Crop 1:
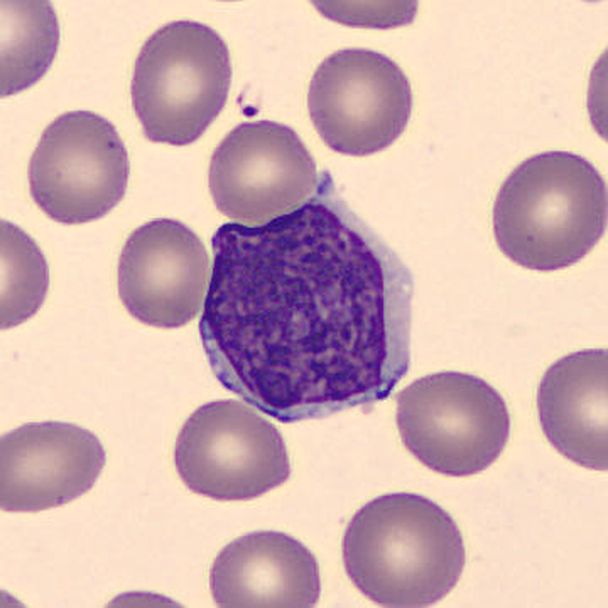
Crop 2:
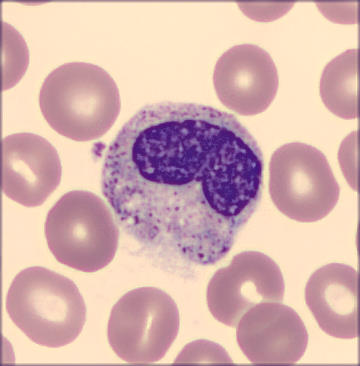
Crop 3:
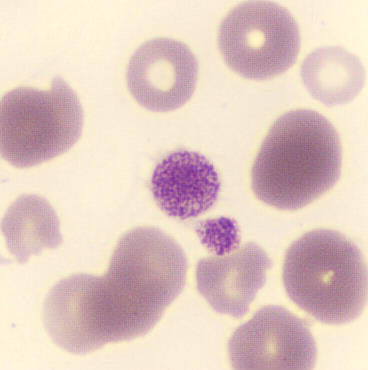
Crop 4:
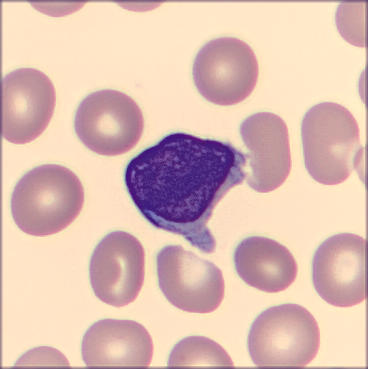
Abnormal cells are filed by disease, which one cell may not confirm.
Separate pictures from peripheral blood smears.
Crop 1: marginal zone lymphoma cell
Crop 2: metamyelocyte
Crop 3: giant platelet
Crop 4: lymphocyte